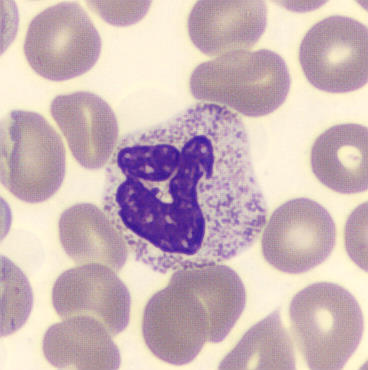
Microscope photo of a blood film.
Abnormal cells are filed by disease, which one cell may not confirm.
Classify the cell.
This is a neutrophil.